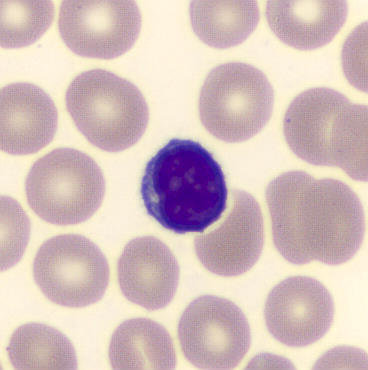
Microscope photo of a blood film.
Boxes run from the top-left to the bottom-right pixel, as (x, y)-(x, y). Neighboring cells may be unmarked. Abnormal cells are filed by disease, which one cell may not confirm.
(138, 134)-(228, 234): lymphocyte